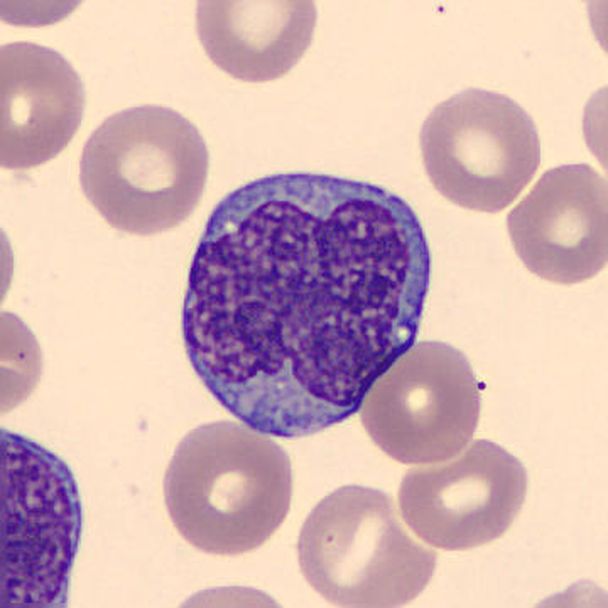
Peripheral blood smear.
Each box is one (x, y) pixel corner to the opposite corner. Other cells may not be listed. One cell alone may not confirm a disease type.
(178, 168) to (434, 439): monoblast